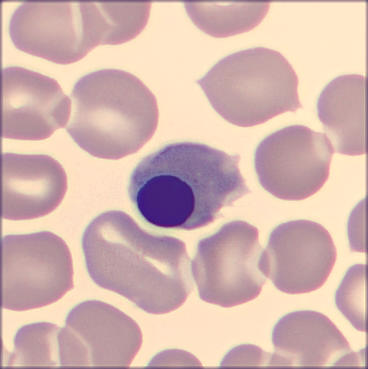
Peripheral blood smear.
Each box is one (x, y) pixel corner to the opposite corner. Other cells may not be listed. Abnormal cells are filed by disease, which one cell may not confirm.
(127, 139) to (245, 231): erythroblast